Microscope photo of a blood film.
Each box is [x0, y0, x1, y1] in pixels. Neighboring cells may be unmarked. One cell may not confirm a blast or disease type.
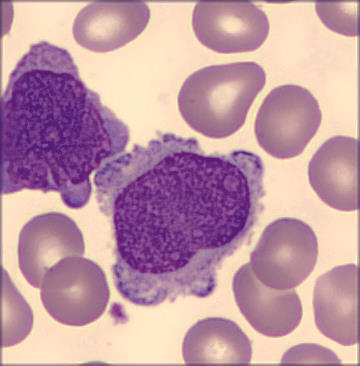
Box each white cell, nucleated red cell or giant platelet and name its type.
Acute promyelocytic leukemia (AML-M3) cell: [0, 42, 128, 204]
Acute promyelocytic leukemia (AML-M3) cell: [96, 130, 267, 304]